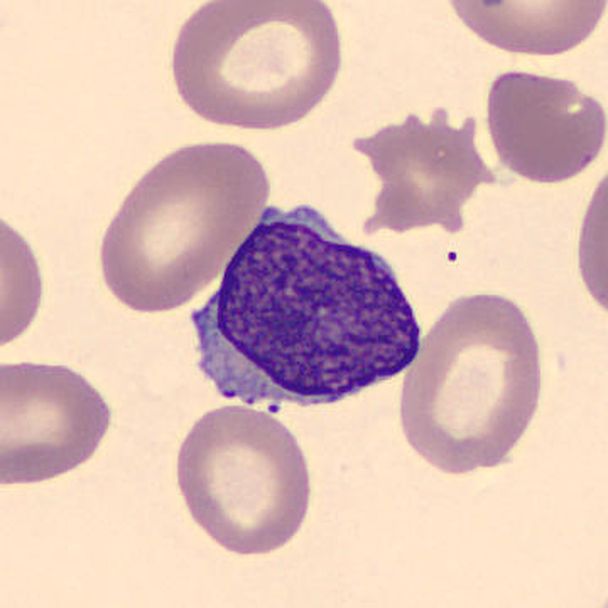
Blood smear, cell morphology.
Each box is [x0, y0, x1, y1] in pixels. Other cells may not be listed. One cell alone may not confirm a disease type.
Undifferentiated blast: [193, 204, 420, 411]